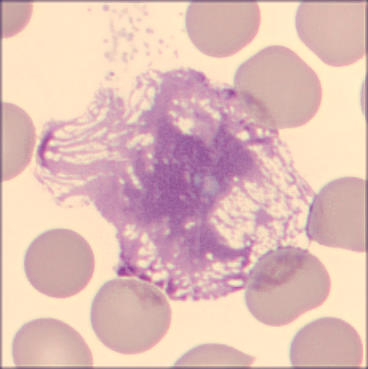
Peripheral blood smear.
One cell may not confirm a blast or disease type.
Lysed cell.